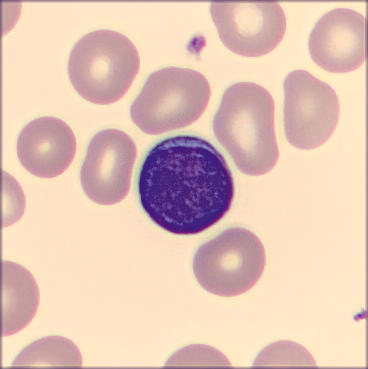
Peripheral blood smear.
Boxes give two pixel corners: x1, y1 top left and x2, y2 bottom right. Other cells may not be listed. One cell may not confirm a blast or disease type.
x1=134 y1=133 x2=234 y2=236: chronic lymphocytic leukemia cell